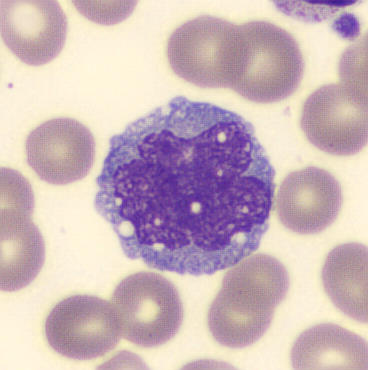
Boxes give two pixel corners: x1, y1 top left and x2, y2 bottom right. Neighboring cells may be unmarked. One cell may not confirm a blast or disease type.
Stained blood film.
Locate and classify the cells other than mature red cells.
Monocyte: x1=90 y1=92 x2=278 y2=279
Monocyte: x1=257 y1=0 x2=360 y2=24